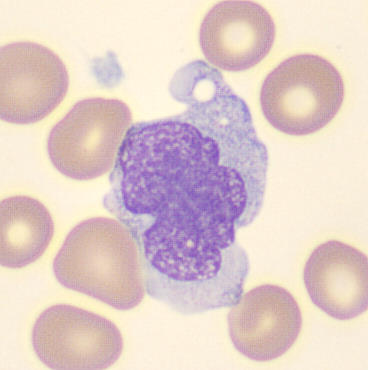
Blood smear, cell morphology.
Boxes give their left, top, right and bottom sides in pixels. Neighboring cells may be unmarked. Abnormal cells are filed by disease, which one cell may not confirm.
left=105, top=60, right=269, bottom=317: monocyte